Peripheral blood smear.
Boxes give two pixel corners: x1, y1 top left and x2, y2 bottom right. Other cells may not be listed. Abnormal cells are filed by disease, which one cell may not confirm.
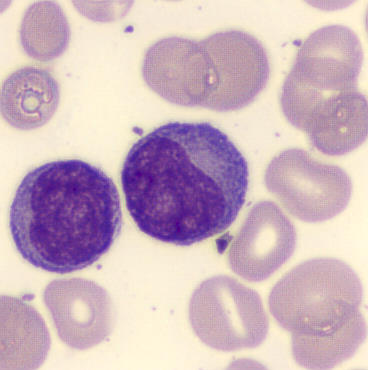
Lymphoblast: x1=5 y1=152 x2=125 y2=276
Lymphoblast: x1=119 y1=116 x2=253 y2=248